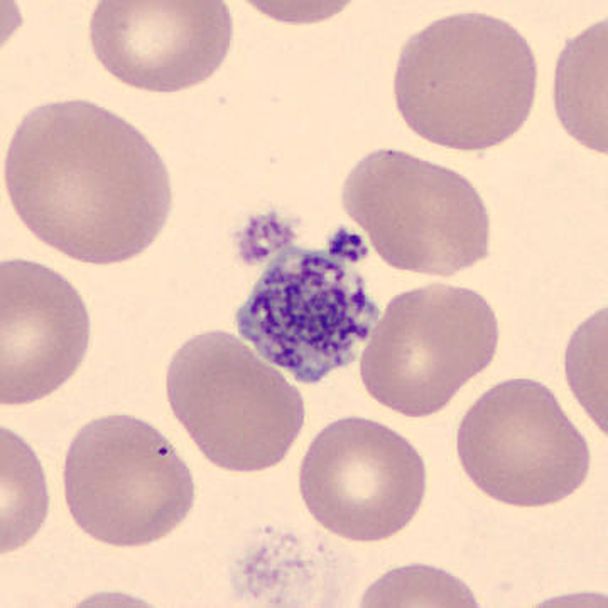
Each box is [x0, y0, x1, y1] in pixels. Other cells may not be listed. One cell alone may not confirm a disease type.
Microscope photo of a blood film.
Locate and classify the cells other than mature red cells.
Giant platelet: [238, 224, 374, 382]